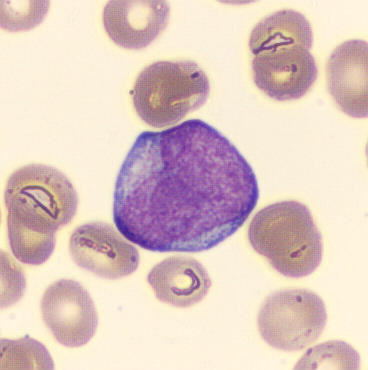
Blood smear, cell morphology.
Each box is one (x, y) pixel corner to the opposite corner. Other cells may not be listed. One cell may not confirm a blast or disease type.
Acute promyelocytic leukemia (AML-M3) cell: (108, 117) to (262, 257)